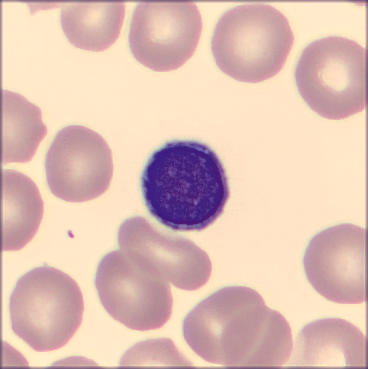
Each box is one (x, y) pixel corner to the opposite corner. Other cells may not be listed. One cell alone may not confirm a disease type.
Peripheral blood smear.
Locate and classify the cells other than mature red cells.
Lymphocyte: (137, 134) to (229, 231)